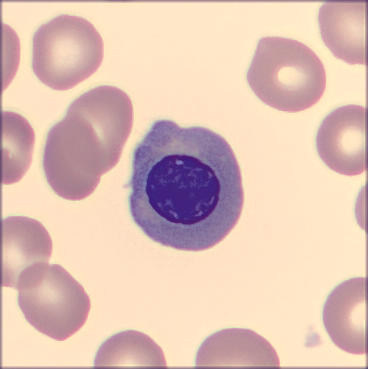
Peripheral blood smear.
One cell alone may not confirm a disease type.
Cell type: erythroblast.